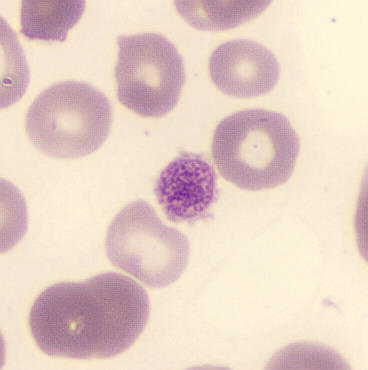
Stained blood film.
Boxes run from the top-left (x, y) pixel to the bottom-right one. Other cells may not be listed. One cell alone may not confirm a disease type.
Giant platelet: (151, 135) to (253, 227)